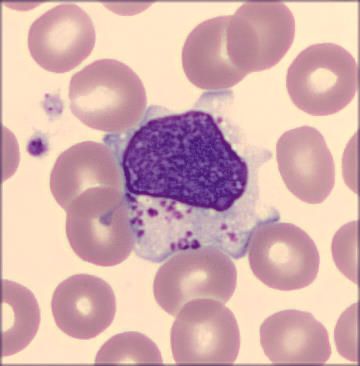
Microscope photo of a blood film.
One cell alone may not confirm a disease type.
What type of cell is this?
Large granular lymphocyte.